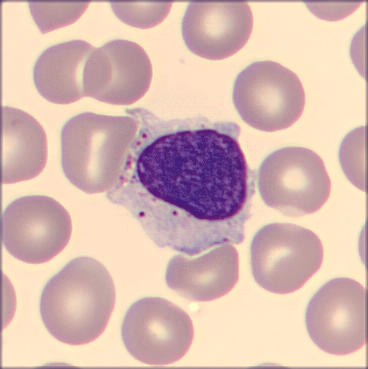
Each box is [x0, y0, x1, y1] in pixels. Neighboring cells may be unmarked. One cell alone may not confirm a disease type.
Microscope photo of a blood film.
Large granular lymphocyte: [110, 114, 254, 258]